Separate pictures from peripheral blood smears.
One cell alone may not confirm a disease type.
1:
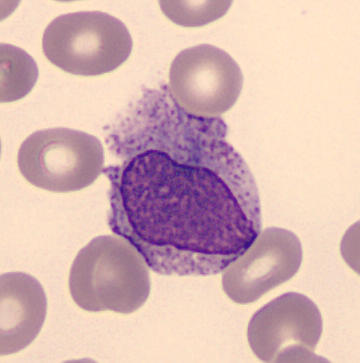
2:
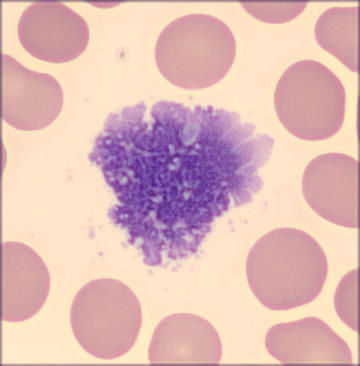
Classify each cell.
1: myelocyte
2: lysed cell